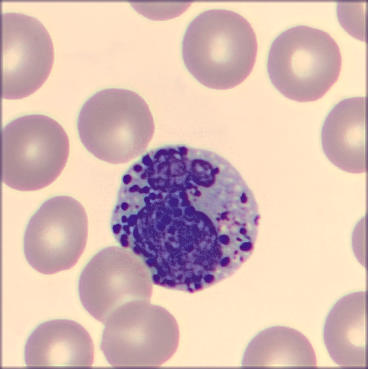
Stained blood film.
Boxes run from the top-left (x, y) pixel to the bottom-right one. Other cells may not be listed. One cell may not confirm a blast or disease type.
(108, 140) to (260, 294): basophil